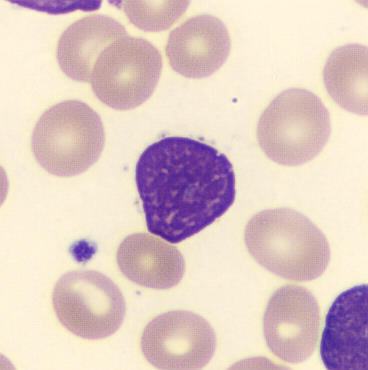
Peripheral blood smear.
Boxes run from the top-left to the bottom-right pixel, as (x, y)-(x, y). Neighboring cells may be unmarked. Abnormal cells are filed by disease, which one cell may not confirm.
Mantle cell lymphoma cell: (133, 133)-(238, 243)